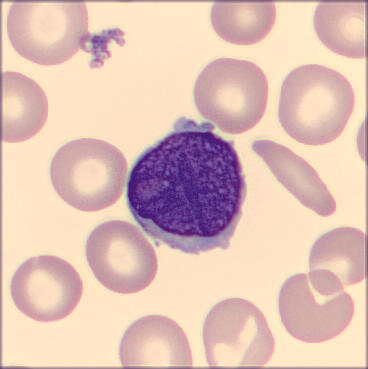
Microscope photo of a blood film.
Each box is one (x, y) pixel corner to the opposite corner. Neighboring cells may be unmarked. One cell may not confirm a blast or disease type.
Sézary cell: (124, 115) to (247, 256)